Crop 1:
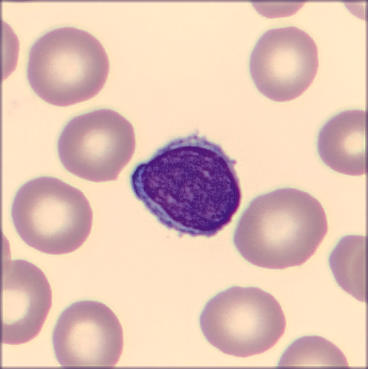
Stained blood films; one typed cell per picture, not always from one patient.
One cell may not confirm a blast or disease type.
Chronic lymphocytic leukemia cell.
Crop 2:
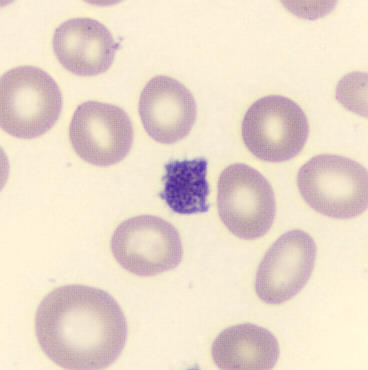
Giant platelet.
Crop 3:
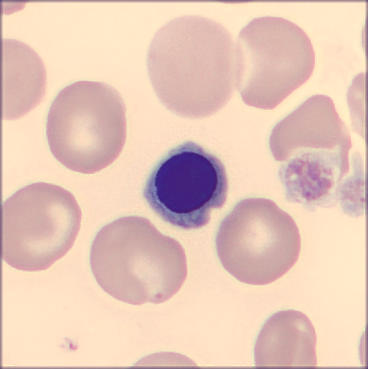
Erythroblast.
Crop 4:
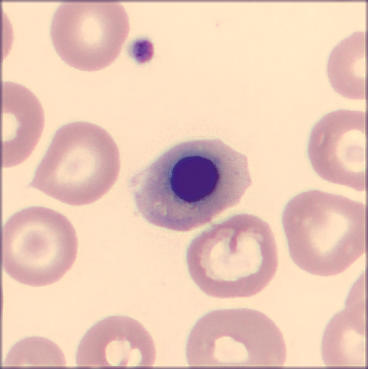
Erythroblast.